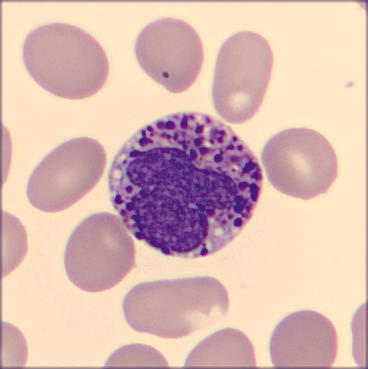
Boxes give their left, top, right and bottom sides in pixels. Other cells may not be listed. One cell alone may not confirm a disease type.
Blood smear, cell morphology.
Basophil: left=107, top=108, right=263, bottom=259